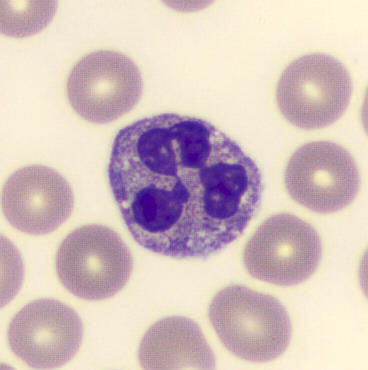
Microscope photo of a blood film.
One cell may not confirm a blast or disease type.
Neutrophil.